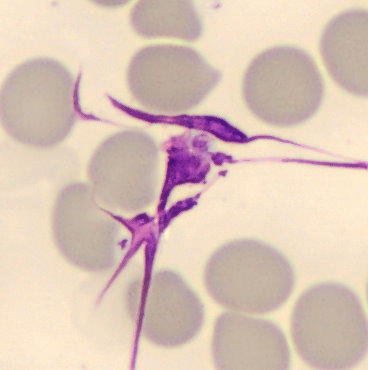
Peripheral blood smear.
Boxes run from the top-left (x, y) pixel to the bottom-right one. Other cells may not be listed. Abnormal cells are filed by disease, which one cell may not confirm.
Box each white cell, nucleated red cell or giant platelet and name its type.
Lysed cell: (100, 90) to (294, 281)